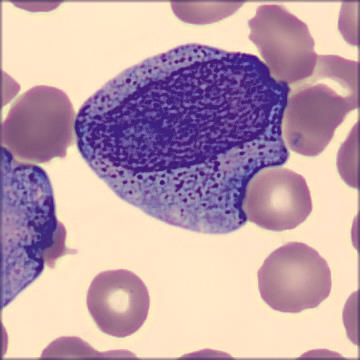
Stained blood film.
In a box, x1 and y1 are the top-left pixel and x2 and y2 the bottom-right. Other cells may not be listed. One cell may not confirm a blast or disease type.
Acute promyelocytic leukemia (AML-M3) cell: x1=77 y1=41 x2=287 y2=237